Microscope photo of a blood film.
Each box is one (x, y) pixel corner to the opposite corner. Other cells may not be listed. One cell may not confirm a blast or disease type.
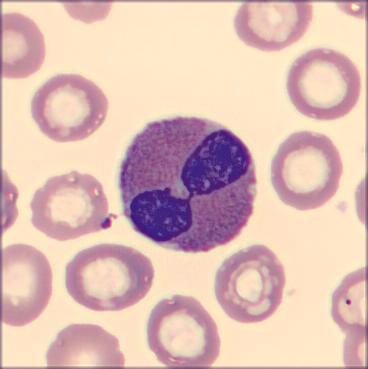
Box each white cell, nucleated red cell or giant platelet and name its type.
Eosinophil: (116, 113) to (258, 256)